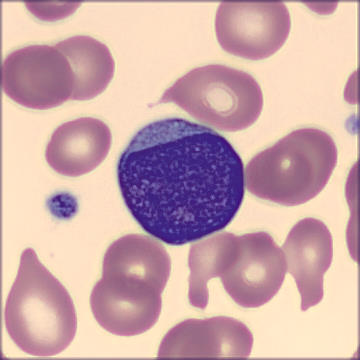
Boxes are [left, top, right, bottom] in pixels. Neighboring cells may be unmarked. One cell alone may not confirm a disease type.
Peripheral blood smear.
[114, 116, 247, 245]: undifferentiated blast